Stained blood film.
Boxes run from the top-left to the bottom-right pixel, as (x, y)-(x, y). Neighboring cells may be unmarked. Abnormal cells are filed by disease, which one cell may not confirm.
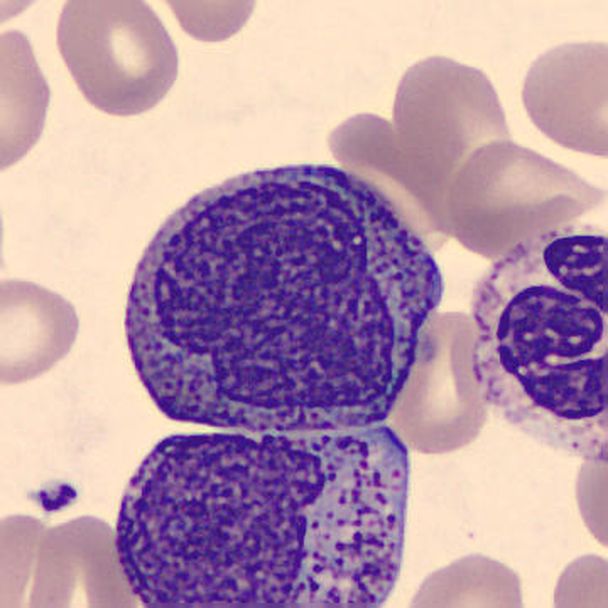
Promyelocyte: (125, 159)-(439, 447)